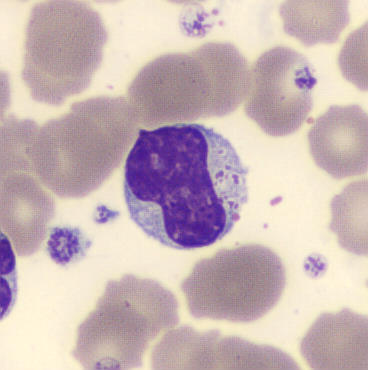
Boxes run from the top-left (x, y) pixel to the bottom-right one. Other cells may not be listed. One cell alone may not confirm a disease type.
Microscope photo of a blood film.
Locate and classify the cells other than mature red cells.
Large granular lymphocyte: (122, 121) to (249, 251)